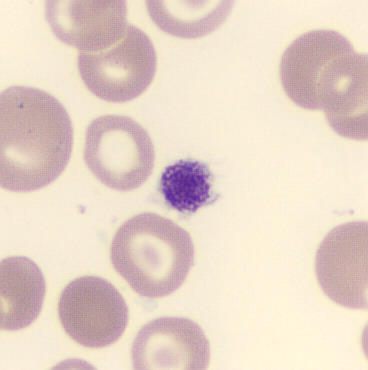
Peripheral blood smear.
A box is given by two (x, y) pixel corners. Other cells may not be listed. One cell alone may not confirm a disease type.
(158, 157)-(218, 215): giant platelet